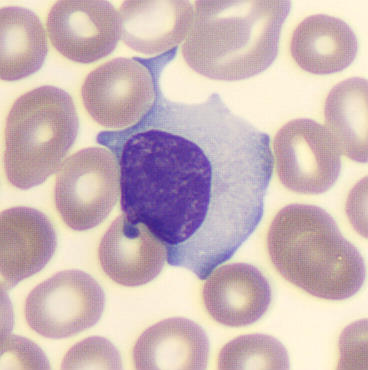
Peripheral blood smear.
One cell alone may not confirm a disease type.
The cell is a hyperbasophilic/activated lymphocyte.